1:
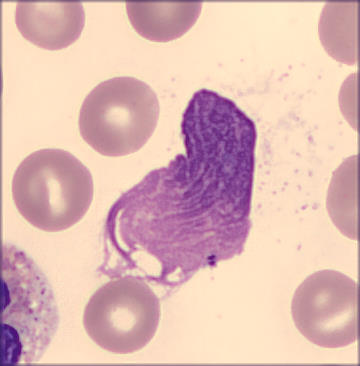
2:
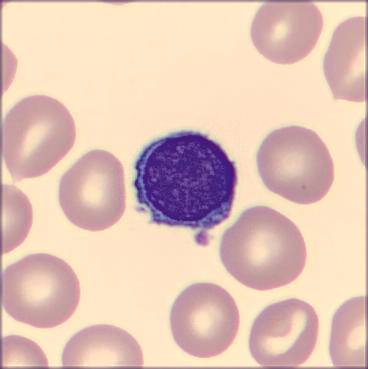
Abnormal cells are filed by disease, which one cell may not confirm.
Cells from blood smears; they may come from different patients.
1: lysed cell
2: chronic lymphocytic leukemia cell